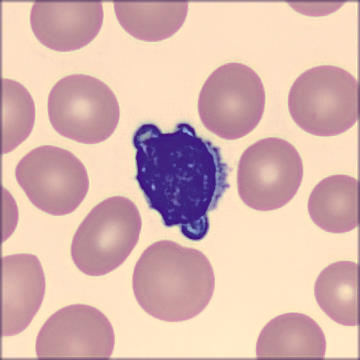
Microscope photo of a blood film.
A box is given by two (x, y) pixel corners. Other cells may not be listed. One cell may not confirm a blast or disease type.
Chronic lymphocytic leukemia cell: (132, 119)-(229, 240)